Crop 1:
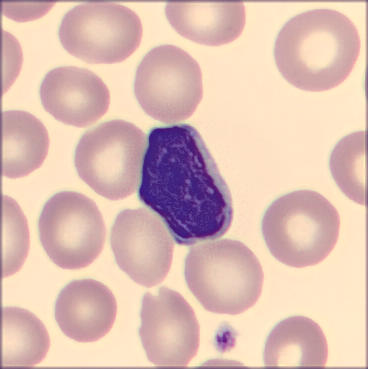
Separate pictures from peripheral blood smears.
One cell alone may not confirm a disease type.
Chronic lymphocytic leukemia cell.
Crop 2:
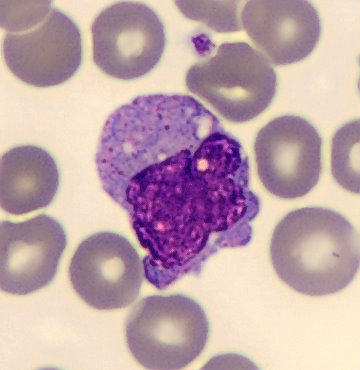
Monocyte.
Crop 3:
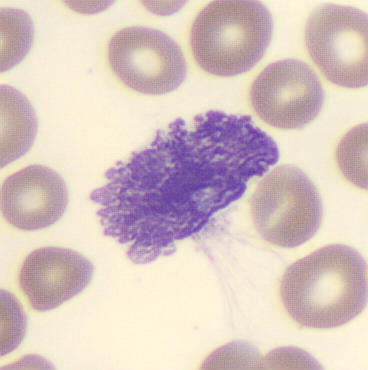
Lysed cell.
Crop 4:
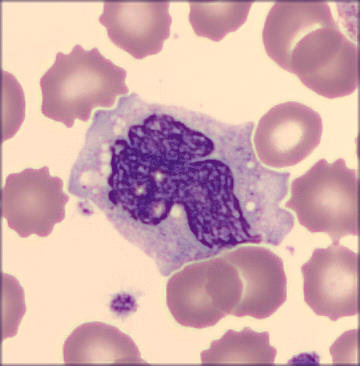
Monocyte.